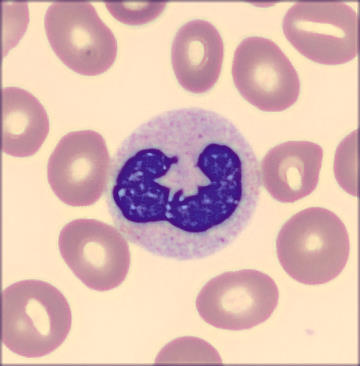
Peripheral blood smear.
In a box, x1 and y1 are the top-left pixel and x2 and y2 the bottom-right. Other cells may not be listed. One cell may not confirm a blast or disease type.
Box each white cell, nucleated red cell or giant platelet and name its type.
Neutrophil: x1=108 y1=107 x2=261 y2=263